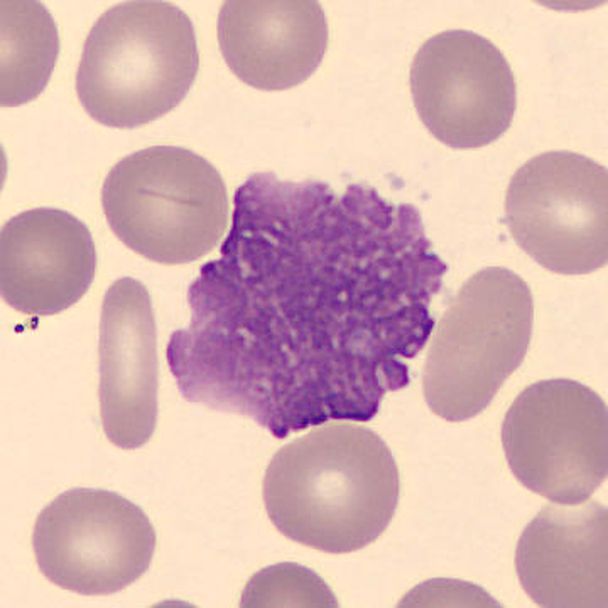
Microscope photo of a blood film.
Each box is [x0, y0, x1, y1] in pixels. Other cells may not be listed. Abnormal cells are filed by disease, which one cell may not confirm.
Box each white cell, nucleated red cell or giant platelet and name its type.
Lysed cell: [166, 173, 447, 440]